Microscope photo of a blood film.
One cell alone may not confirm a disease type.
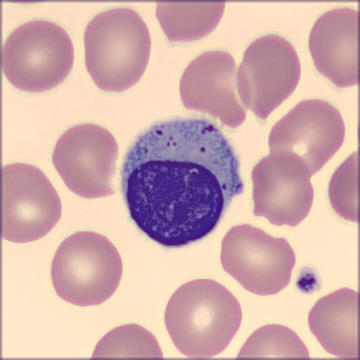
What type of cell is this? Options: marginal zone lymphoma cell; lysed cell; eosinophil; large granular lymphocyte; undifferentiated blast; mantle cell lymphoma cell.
Large granular lymphocyte.